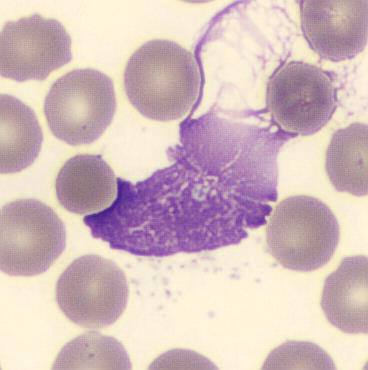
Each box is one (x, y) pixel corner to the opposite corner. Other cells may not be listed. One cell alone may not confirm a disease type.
Blood smear, cell morphology.
Lysed cell: (83, 140) to (277, 259)